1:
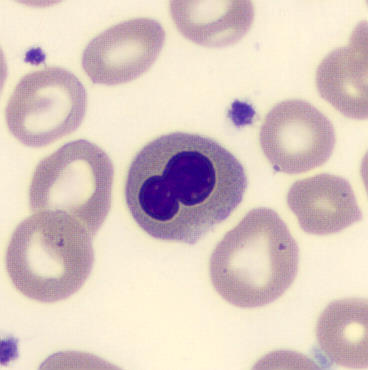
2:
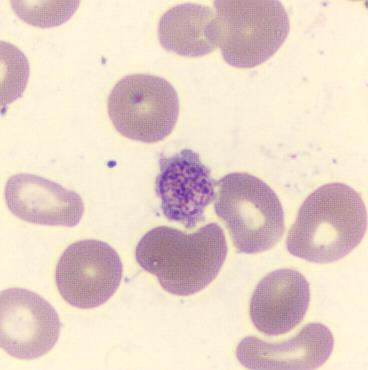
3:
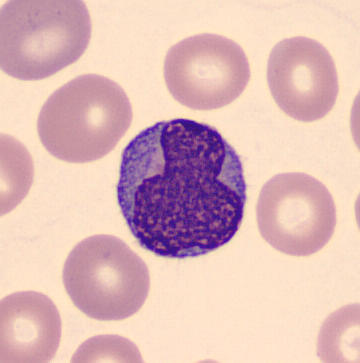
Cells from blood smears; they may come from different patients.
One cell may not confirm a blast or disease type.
1: erythroblast
2: giant platelet
3: marginal zone lymphoma cell